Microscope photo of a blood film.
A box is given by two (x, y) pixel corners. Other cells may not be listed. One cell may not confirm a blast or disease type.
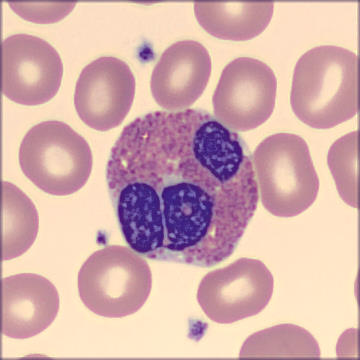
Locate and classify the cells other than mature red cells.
Eosinophil: (105, 106)-(259, 268)